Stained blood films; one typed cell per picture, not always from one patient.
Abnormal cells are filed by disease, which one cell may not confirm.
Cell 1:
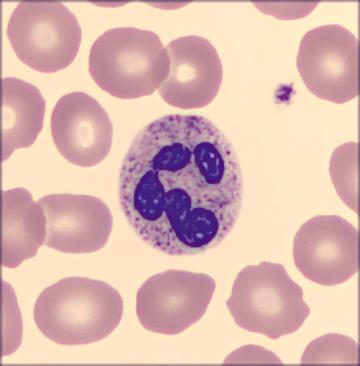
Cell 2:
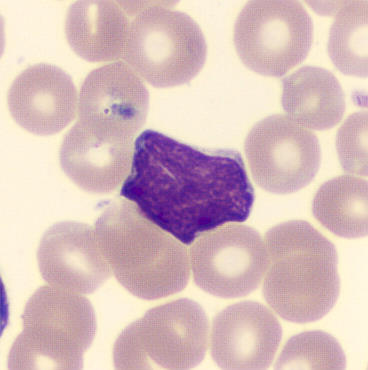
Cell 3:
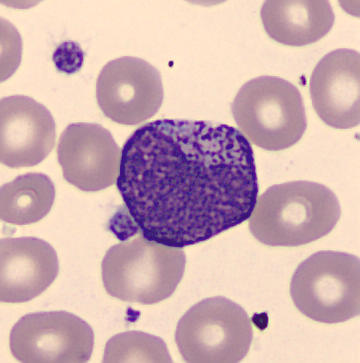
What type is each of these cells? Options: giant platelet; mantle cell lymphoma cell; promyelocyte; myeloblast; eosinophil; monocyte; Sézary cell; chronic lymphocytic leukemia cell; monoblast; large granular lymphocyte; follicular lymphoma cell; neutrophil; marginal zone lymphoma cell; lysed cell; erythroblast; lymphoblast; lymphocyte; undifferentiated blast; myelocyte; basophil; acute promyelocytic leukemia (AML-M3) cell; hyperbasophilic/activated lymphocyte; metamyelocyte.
Cell 1: neutrophil
Cell 2: follicular lymphoma cell
Cell 3: promyelocyte